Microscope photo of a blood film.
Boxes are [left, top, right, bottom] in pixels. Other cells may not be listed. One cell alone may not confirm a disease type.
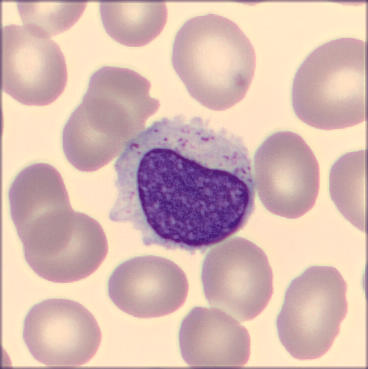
Large granular lymphocyte: [112, 114, 254, 253]